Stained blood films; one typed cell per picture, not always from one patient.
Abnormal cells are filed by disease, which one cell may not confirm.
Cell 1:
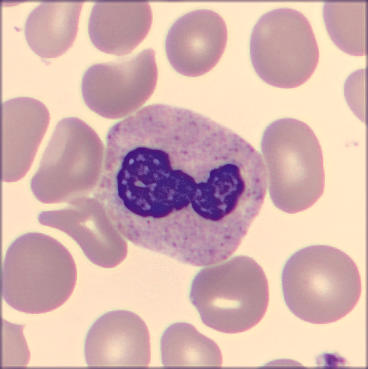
Neutrophil.
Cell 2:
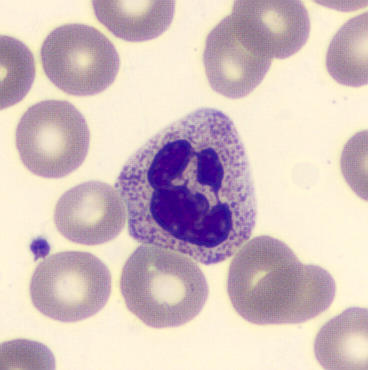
Neutrophil.
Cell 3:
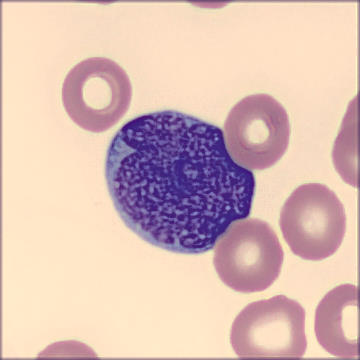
Undifferentiated blast.
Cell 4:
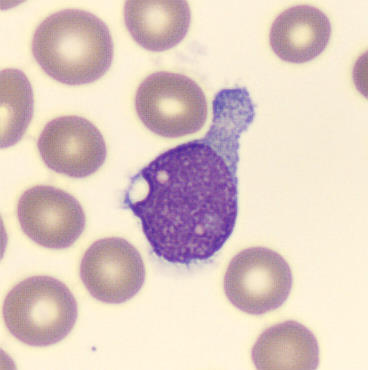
Undifferentiated blast.
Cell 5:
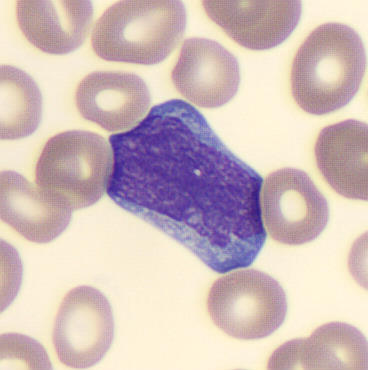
Undifferentiated blast.
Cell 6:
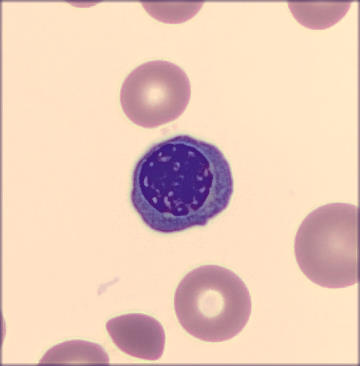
Erythroblast.
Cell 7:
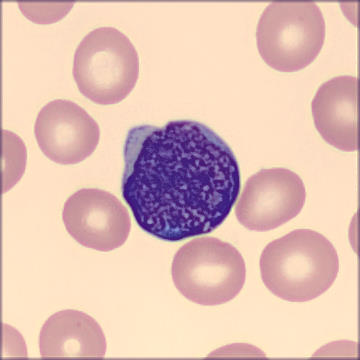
Undifferentiated blast.
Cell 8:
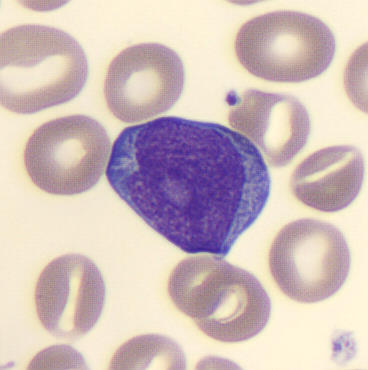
Undifferentiated blast.